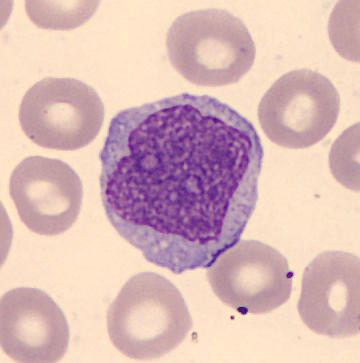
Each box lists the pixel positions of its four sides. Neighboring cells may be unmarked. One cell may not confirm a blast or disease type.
Microscope photo of a blood film.
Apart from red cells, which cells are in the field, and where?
Mantle cell lymphoma cell: left=95, top=89, right=264, bottom=275